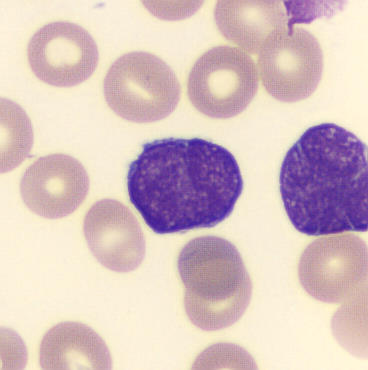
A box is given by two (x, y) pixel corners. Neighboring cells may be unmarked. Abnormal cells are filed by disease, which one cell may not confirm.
Peripheral blood smear.
(125, 133)-(246, 236): mantle cell lymphoma cell
(274, 120)-(368, 237): mantle cell lymphoma cell